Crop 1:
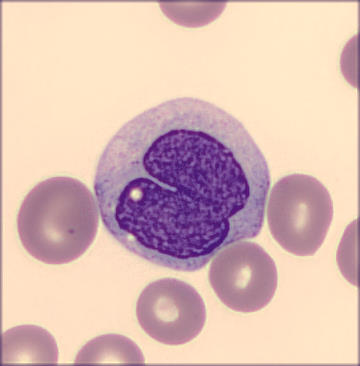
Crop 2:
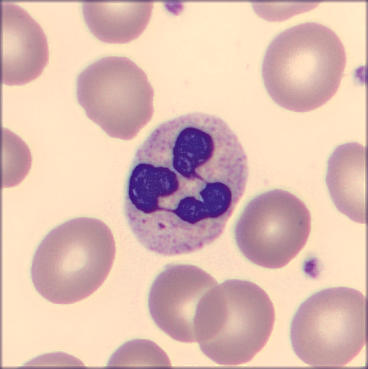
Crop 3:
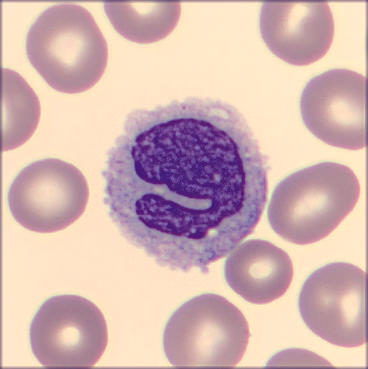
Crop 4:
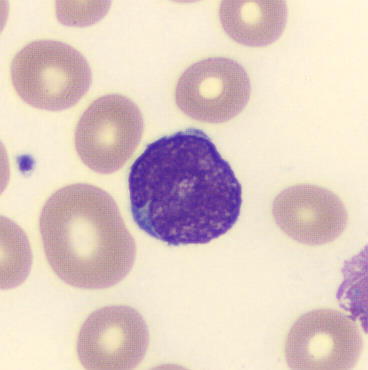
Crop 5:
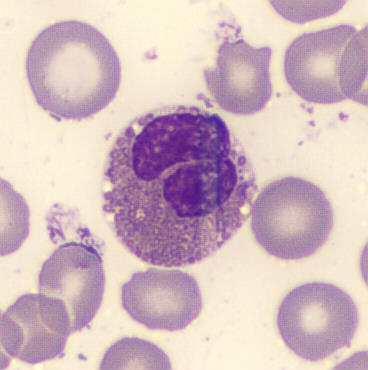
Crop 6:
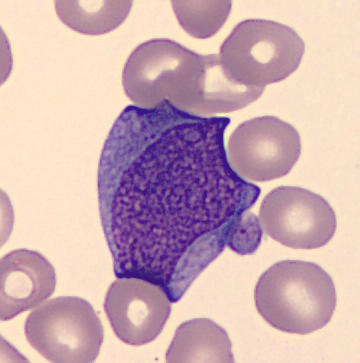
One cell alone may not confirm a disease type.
Separate pictures from peripheral blood smears.
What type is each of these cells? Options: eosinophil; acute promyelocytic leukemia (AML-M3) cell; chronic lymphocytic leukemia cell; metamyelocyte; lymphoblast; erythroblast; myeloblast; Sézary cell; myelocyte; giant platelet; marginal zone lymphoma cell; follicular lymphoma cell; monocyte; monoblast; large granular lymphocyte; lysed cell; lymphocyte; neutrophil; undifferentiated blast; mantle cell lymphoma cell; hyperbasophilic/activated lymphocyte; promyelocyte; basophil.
Crop 1: monocyte
Crop 2: neutrophil
Crop 3: monocyte
Crop 4: mantle cell lymphoma cell
Crop 5: eosinophil
Crop 6: myeloblast